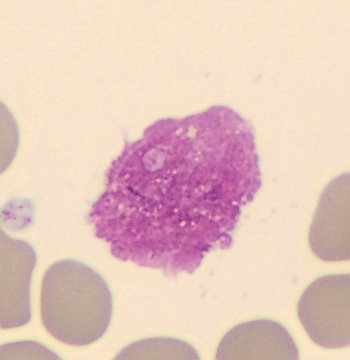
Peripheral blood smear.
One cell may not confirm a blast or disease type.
The cell is a lysed cell.